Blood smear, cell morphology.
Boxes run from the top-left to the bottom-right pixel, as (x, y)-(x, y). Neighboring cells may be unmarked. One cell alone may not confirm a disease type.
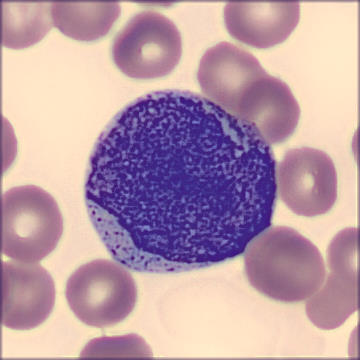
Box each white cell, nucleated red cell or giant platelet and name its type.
Acute promyelocytic leukemia (AML-M3) cell: (82, 87)-(275, 275)